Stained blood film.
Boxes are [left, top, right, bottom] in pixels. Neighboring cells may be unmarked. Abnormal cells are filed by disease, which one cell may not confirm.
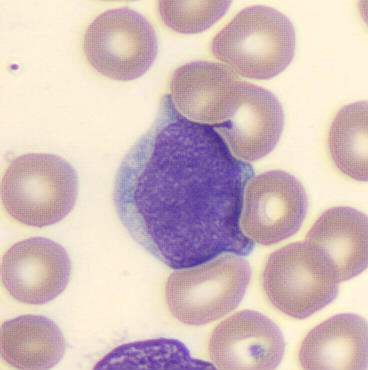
Mantle cell lymphoma cell: [109, 112, 259, 274]